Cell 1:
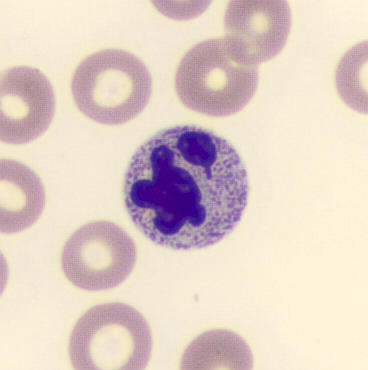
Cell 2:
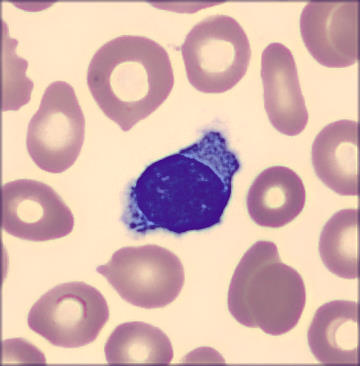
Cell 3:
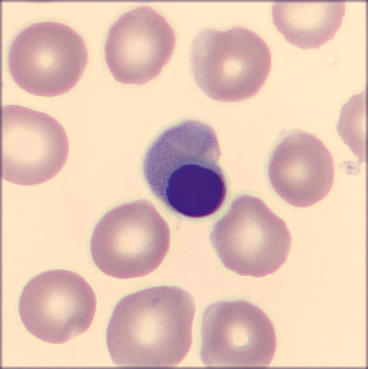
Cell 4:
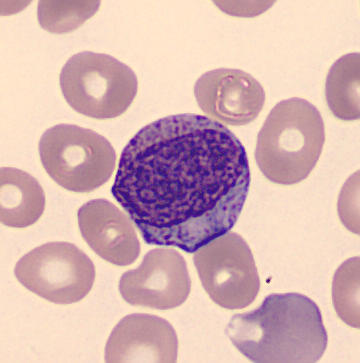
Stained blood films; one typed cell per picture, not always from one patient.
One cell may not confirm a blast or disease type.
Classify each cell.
Cell 1: neutrophil
Cell 2: lymphocyte
Cell 3: erythroblast
Cell 4: myelocyte